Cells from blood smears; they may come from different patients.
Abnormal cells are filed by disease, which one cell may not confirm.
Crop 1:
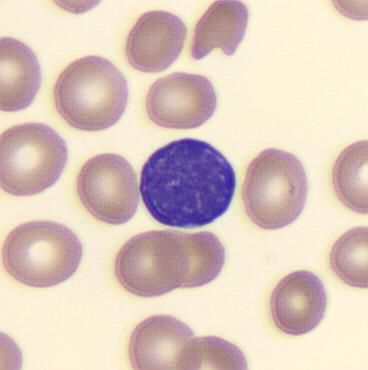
Lymphoblast.
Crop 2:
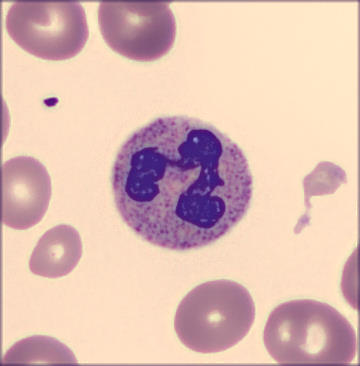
Neutrophil.
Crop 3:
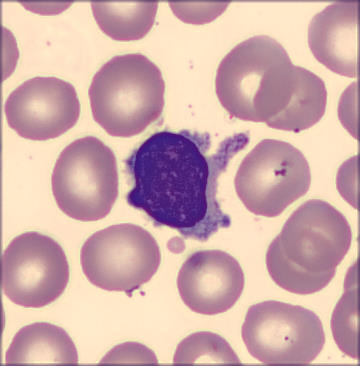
Large granular lymphocyte.
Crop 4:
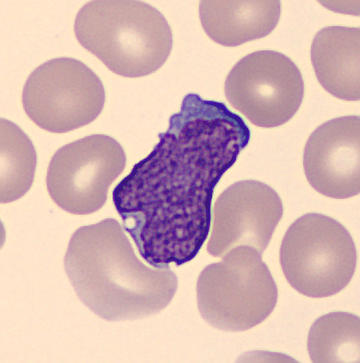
Lymphoblast.
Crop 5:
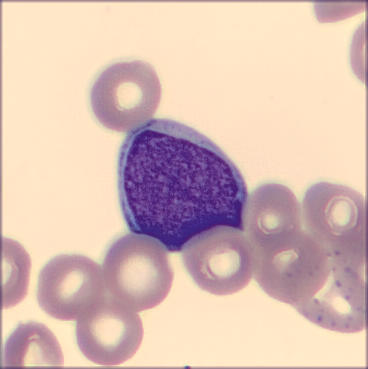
Undifferentiated blast.
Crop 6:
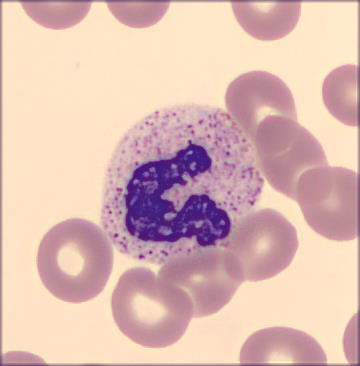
Neutrophil.